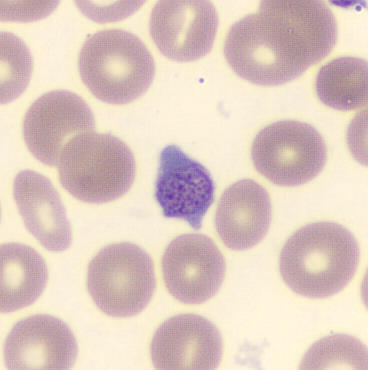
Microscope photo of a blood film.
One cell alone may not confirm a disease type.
Giant platelet.